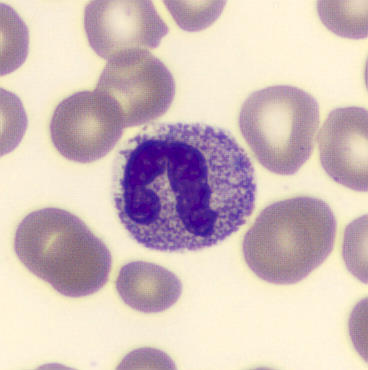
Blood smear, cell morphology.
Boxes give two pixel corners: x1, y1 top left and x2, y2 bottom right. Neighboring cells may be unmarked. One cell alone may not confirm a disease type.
x1=108 y1=118 x2=259 y2=256: neutrophil